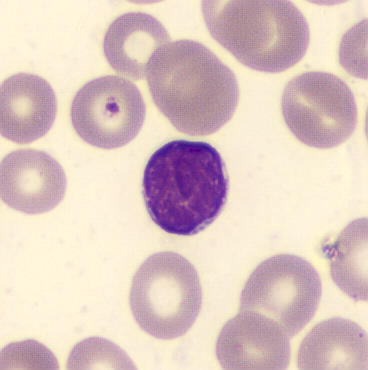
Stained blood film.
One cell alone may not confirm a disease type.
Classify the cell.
The cell is a lymphocyte.